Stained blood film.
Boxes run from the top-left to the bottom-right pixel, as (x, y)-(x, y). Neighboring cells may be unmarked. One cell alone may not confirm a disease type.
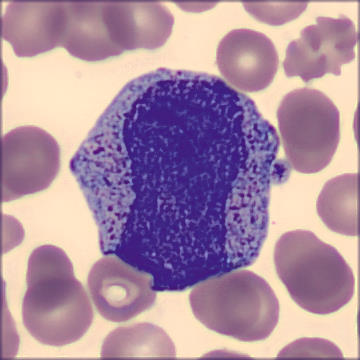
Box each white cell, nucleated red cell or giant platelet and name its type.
Acute promyelocytic leukemia (AML-M3) cell: (72, 64)-(276, 290)